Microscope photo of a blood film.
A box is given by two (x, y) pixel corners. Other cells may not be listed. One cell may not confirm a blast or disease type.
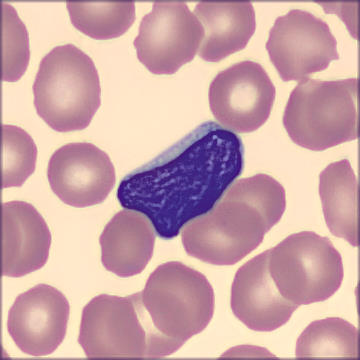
Chronic lymphocytic leukemia cell: (118, 117)-(247, 240)